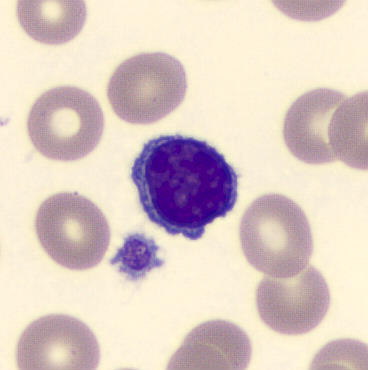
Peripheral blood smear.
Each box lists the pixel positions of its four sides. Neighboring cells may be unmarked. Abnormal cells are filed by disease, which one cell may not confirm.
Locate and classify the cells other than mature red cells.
Lymphocyte: left=129, top=132, right=241, bottom=239